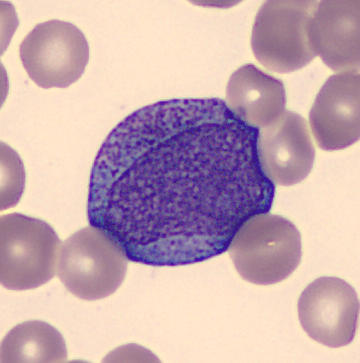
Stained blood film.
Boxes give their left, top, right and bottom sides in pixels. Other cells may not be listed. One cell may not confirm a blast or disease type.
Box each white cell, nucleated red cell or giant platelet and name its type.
Promyelocyte: left=83, top=96, right=271, bottom=270